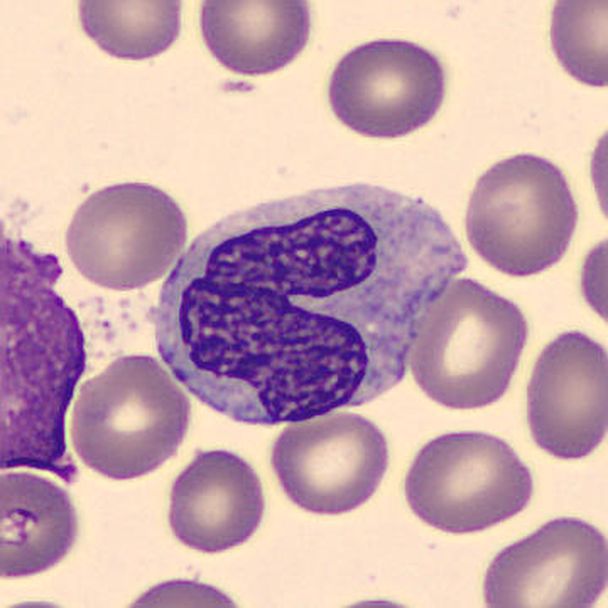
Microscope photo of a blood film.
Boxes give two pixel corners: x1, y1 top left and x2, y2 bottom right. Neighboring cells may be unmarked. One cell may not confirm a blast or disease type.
x1=154 y1=177 x2=467 y2=428: monocyte